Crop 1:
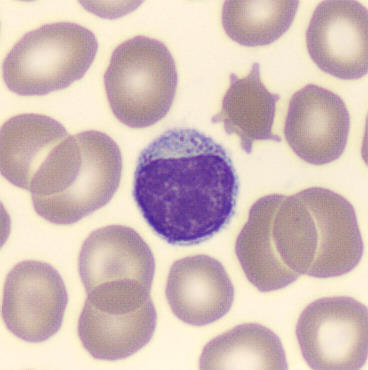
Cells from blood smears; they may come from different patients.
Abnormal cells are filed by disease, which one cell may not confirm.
Large granular lymphocyte.
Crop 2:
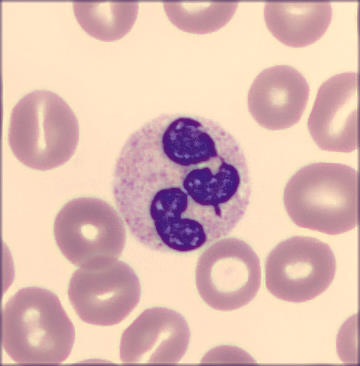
Neutrophil.
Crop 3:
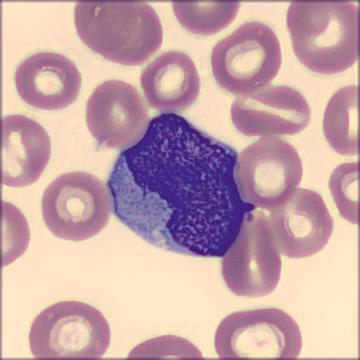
Myeloblast.
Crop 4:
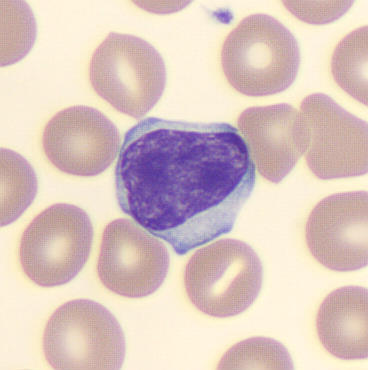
Chronic lymphocytic leukemia cell.
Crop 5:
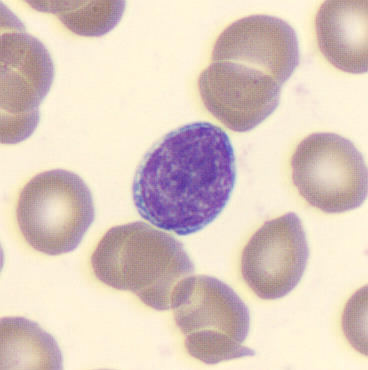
Chronic lymphocytic leukemia cell.
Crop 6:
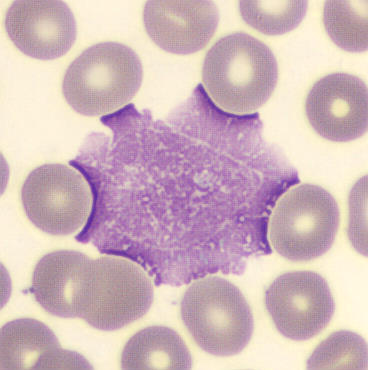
Lysed cell.
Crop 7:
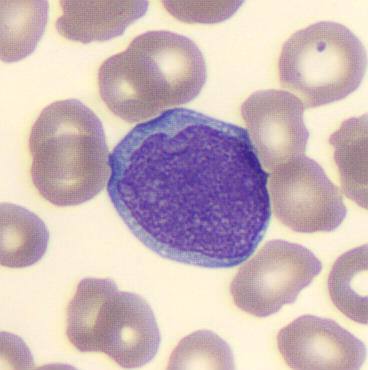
Myeloblast.
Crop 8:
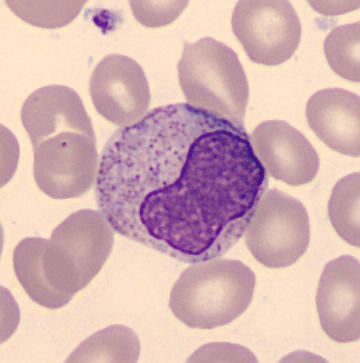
Metamyelocyte.